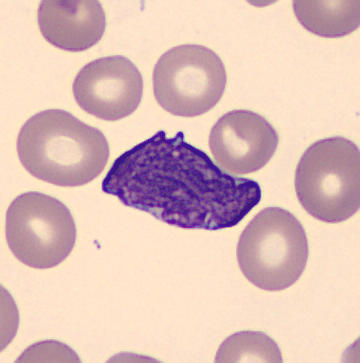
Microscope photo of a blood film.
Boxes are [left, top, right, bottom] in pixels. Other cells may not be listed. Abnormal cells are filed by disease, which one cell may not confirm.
Lymphoblast: [99, 127, 259, 233]